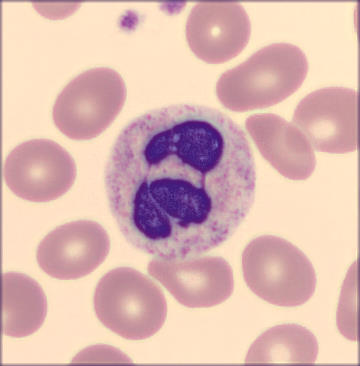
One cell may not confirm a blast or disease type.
Peripheral blood smear.
Cell type: neutrophil.